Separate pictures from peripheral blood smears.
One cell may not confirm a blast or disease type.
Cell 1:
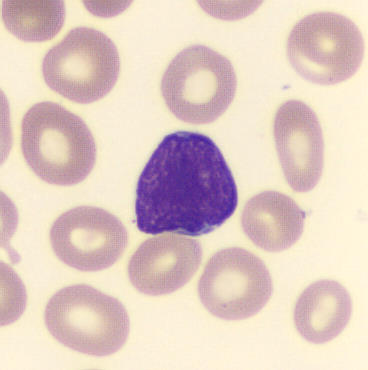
Mantle cell lymphoma cell.
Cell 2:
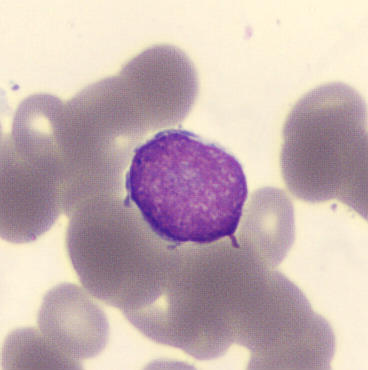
Undifferentiated blast.
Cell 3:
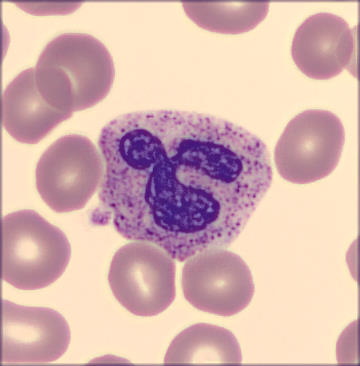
Neutrophil.